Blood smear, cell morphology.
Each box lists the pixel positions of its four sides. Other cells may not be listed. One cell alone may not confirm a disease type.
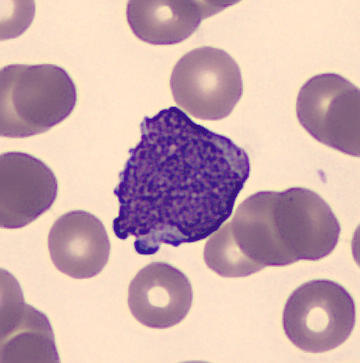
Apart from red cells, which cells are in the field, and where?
Acute promyelocytic leukemia (AML-M3) cell: left=112, top=103, right=250, bottom=250